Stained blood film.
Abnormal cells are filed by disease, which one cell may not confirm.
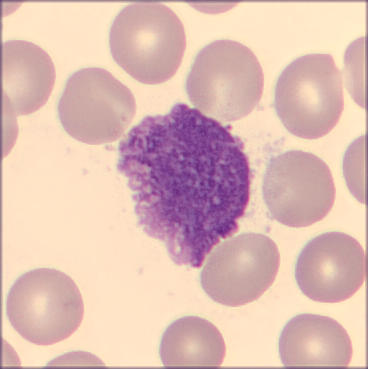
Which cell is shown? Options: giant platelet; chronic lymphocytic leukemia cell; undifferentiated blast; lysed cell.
The cell is a lysed cell.